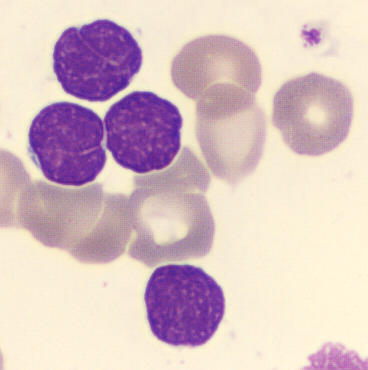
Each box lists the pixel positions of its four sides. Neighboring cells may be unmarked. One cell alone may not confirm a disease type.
Microscope photo of a blood film.
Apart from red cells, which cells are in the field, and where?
4 cells are marked: follicular lymphoma cell (4).
Follicular lymphoma cell: left=25, top=101, right=107, bottom=186
Follicular lymphoma cell: left=50, top=18, right=143, bottom=101
Follicular lymphoma cell: left=104, top=90, right=184, bottom=172
Follicular lymphoma cell: left=143, top=263, right=226, bottom=348